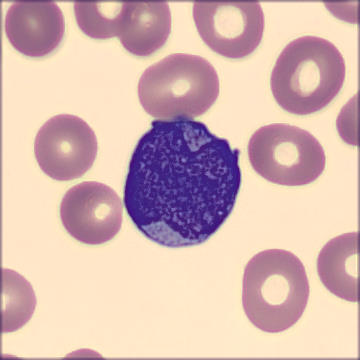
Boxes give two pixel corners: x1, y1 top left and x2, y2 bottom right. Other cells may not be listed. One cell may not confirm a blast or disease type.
Blood smear, cell morphology.
x1=122 y1=114 x2=243 y2=251: acute promyelocytic leukemia (AML-M3) cell